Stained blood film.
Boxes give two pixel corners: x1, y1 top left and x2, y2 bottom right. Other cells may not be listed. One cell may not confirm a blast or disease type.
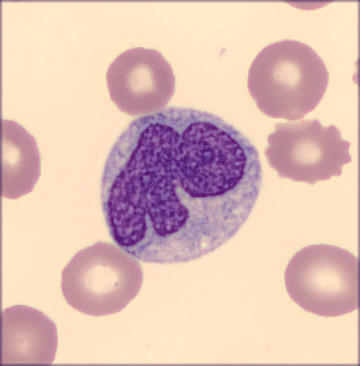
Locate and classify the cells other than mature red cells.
Monocyte: x1=97 y1=104 x2=262 y2=265